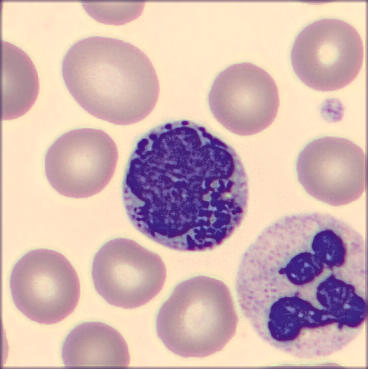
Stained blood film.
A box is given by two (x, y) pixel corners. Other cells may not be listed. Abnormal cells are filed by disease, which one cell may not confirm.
Basophil: (120, 118)-(250, 254)
Neutrophil: (235, 208)-(366, 366)